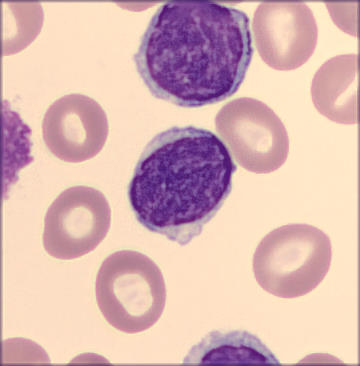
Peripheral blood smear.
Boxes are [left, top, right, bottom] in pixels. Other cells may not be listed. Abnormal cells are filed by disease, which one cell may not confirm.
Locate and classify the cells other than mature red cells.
Chronic lymphocytic leukemia cell: [126, 123, 235, 244]
Chronic lymphocytic leukemia cell: [135, 0, 253, 110]